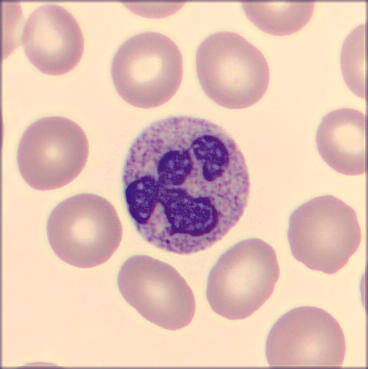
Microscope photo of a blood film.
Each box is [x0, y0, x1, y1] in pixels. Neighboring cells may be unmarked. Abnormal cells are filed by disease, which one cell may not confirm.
Neutrophil: [119, 114, 252, 257]